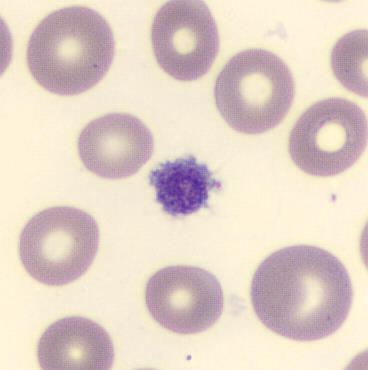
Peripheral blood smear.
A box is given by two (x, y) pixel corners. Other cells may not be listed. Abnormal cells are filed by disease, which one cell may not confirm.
Giant platelet: (147, 155)-(218, 219)